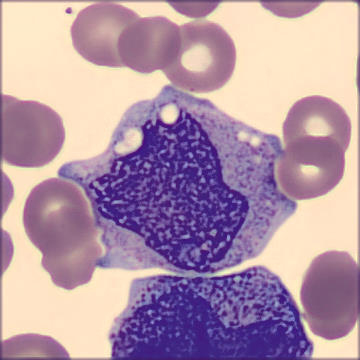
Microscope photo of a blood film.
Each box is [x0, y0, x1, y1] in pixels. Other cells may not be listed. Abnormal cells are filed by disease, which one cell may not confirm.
[75, 86, 295, 277]: acute promyelocytic leukemia (AML-M3) cell
[99, 263, 312, 360]: acute promyelocytic leukemia (AML-M3) cell